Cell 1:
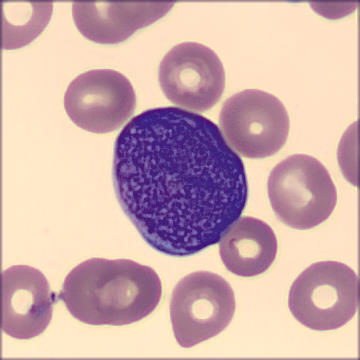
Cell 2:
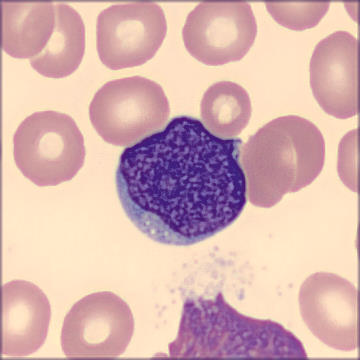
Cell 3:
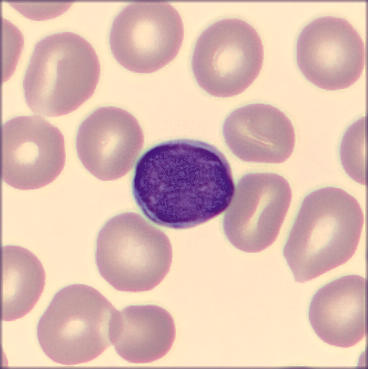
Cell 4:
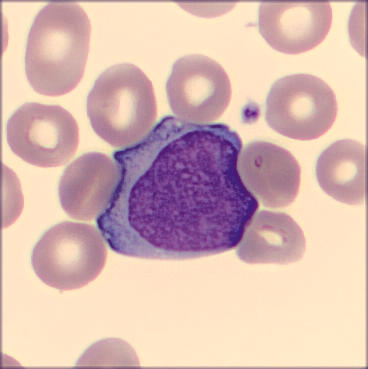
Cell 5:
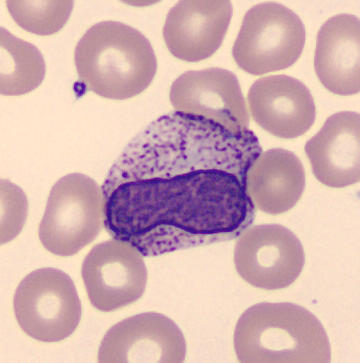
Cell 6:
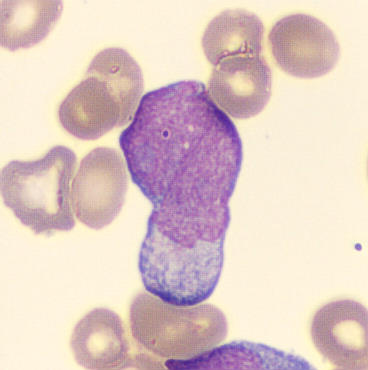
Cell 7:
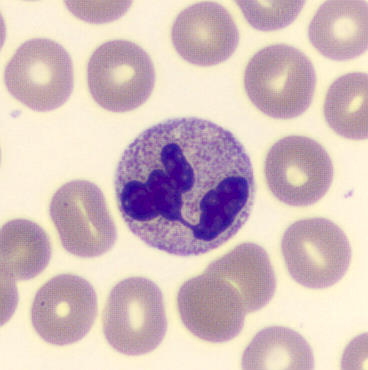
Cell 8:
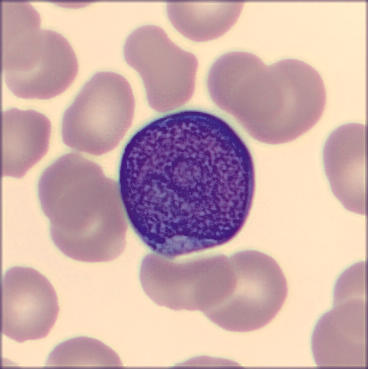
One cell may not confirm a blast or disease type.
Cells from blood smears; they may come from different patients.
Cell 1: acute promyelocytic leukemia (AML-M3) cell
Cell 2: undifferentiated blast
Cell 3: chronic lymphocytic leukemia cell
Cell 4: undifferentiated blast
Cell 5: metamyelocyte
Cell 6: lysed cell
Cell 7: neutrophil
Cell 8: myeloblast